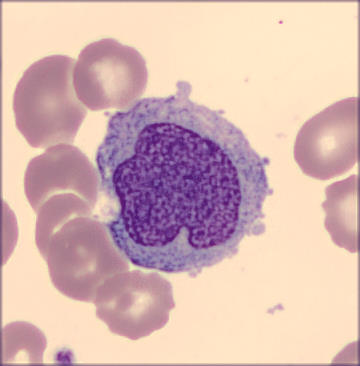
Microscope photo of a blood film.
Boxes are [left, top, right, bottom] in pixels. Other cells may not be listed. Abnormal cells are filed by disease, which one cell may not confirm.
Monocyte: [93, 86, 271, 278]